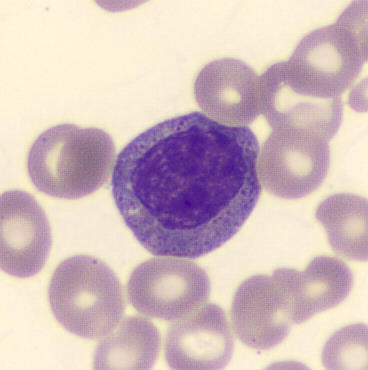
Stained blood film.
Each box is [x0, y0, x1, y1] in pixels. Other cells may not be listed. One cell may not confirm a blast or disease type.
Myelocyte: [110, 108, 265, 260]